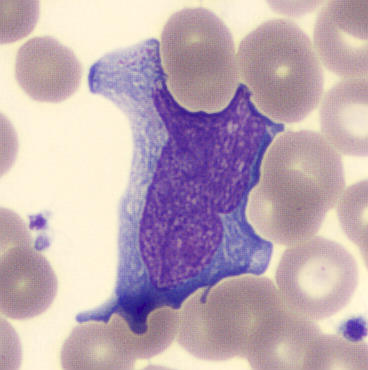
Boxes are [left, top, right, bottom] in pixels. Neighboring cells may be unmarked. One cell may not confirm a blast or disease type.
Peripheral blood smear.
Hyperbasophilic/activated lymphocyte: [104, 43, 279, 347]